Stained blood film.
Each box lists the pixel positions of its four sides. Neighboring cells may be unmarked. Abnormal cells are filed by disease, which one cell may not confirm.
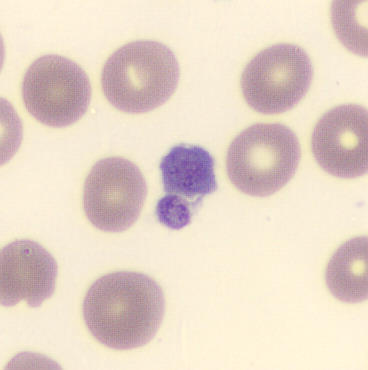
Giant platelet: left=157, top=133, right=218, bottom=219